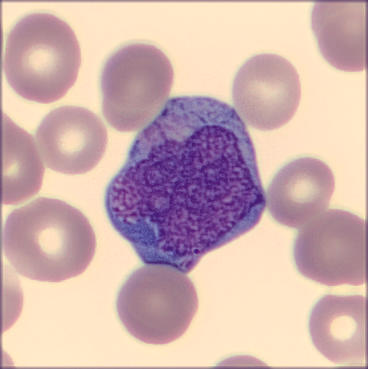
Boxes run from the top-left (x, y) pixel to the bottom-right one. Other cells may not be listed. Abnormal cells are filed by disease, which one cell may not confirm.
Microscope photo of a blood film.
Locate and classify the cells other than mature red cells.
Myeloblast: (102, 95) to (267, 275)